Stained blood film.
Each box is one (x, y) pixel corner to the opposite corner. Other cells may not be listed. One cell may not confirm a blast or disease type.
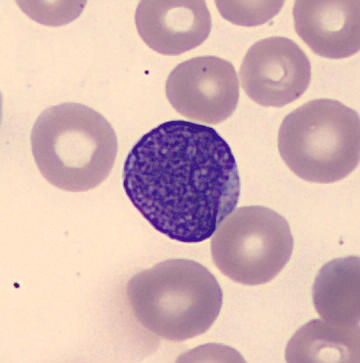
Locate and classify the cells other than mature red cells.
Undifferentiated blast: (121, 119) to (242, 243)